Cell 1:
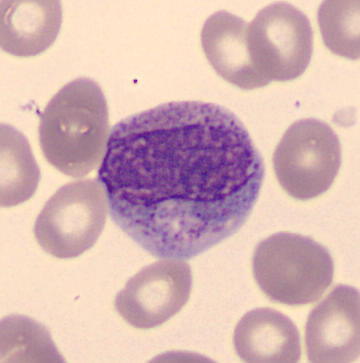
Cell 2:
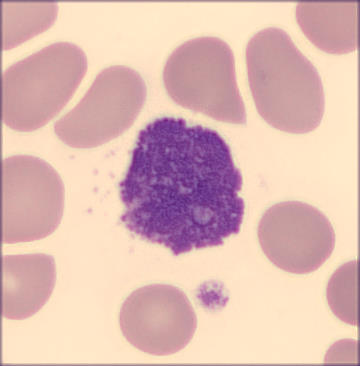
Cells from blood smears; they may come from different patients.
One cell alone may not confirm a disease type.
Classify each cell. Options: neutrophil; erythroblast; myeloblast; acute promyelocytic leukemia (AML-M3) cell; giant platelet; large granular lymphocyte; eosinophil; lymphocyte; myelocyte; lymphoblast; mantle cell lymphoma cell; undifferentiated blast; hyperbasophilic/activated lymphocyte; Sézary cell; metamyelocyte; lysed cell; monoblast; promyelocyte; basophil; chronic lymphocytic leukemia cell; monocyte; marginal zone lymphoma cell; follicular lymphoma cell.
Cell 1: monocyte
Cell 2: lysed cell